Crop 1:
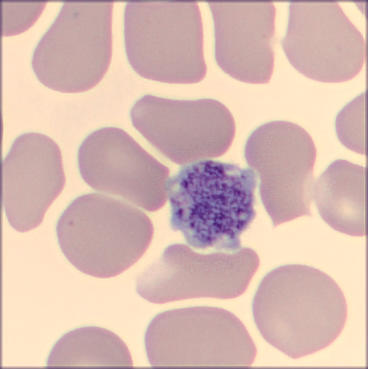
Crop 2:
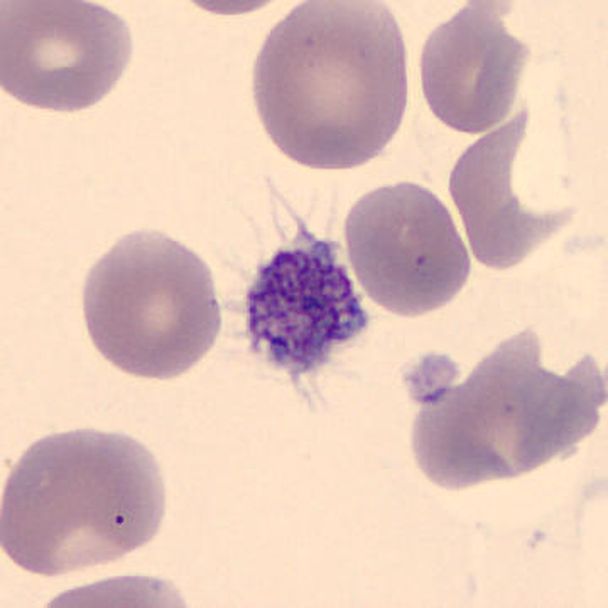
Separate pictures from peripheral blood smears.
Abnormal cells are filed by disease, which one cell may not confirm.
Crop 1: giant platelet
Crop 2: giant platelet